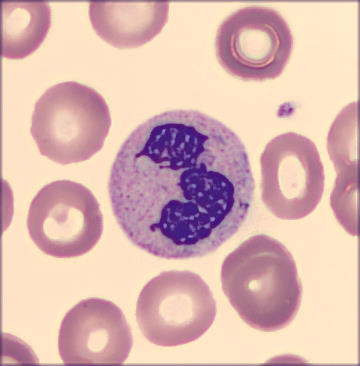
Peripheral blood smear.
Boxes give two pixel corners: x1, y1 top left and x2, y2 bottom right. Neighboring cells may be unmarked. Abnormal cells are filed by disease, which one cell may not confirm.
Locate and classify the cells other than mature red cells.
Neutrophil: x1=107 y1=108 x2=254 y2=261